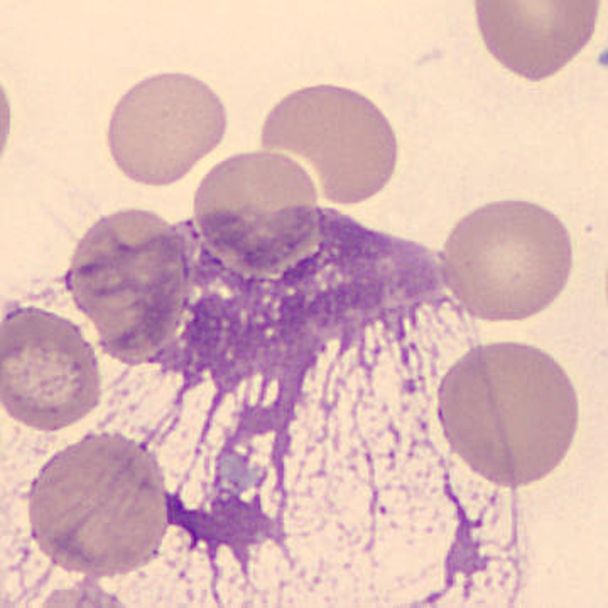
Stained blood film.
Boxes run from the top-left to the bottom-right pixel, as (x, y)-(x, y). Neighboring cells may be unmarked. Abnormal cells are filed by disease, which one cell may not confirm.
Lysed cell: (112, 189)-(456, 553)